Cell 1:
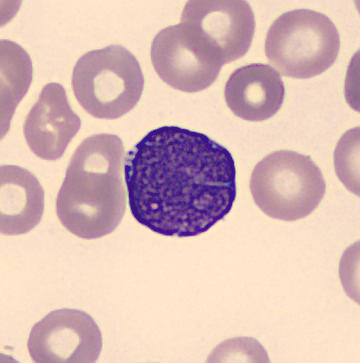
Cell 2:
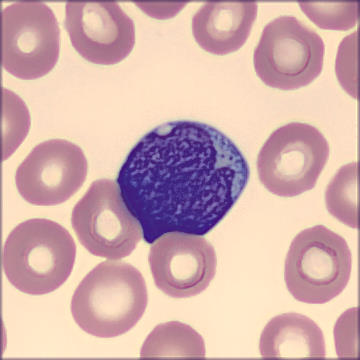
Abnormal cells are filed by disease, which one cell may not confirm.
Cells from blood smears; they may come from different patients.
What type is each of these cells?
Cell 1: lymphoblast
Cell 2: undifferentiated blast